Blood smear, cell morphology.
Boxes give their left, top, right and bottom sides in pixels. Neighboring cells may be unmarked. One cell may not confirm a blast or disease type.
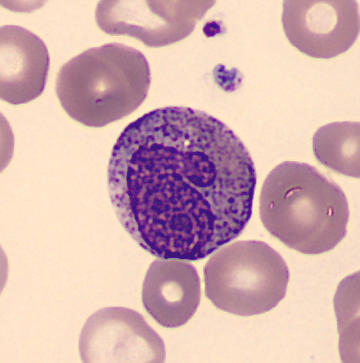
Metamyelocyte: left=105, top=105, right=256, bottom=261